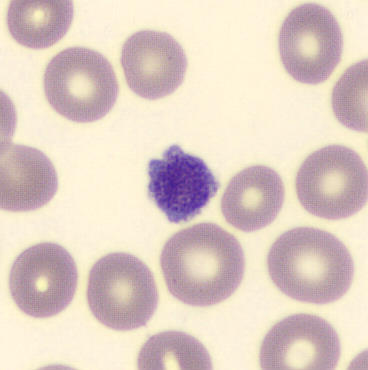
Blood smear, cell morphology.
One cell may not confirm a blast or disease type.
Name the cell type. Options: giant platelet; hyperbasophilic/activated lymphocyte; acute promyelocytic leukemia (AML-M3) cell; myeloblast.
Giant platelet.